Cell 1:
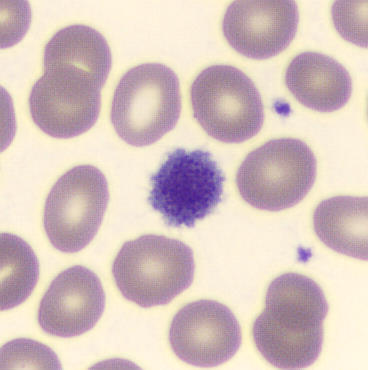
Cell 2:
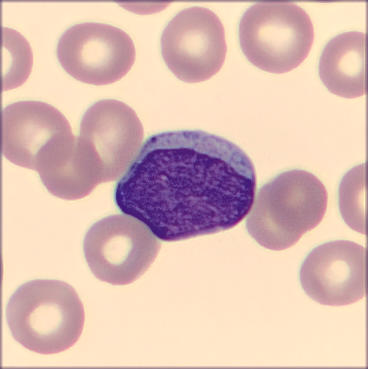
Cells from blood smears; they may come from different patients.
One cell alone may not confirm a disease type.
Cell 1: giant platelet
Cell 2: undifferentiated blast